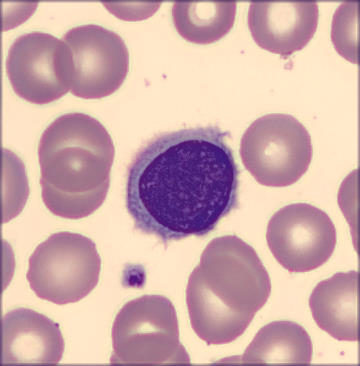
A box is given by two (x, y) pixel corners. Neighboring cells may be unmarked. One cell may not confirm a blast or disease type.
Peripheral blood smear.
(124, 123)-(239, 242): large granular lymphocyte